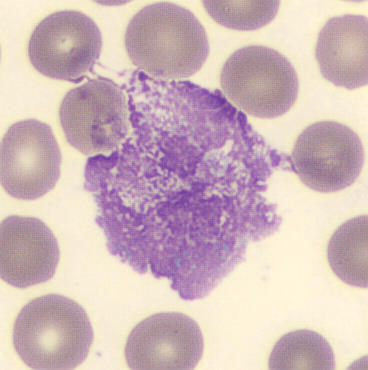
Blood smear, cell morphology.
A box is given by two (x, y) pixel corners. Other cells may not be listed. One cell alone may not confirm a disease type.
Lysed cell: (82, 64)-(281, 301)